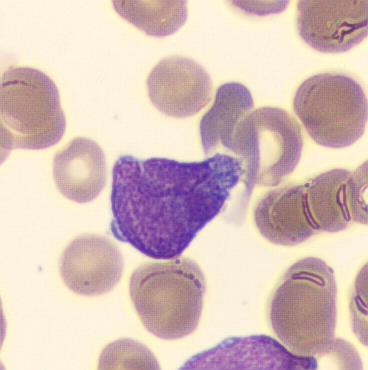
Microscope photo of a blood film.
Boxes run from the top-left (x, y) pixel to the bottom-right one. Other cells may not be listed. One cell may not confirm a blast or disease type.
Acute promyelocytic leukemia (AML-M3) cell: (105, 150) to (240, 262)